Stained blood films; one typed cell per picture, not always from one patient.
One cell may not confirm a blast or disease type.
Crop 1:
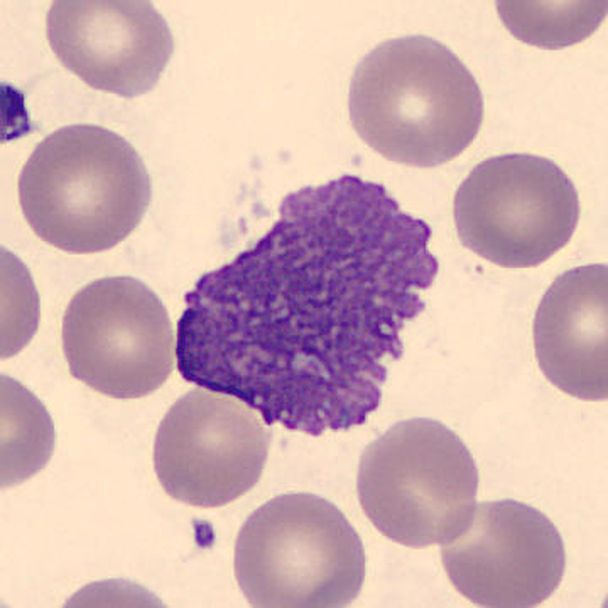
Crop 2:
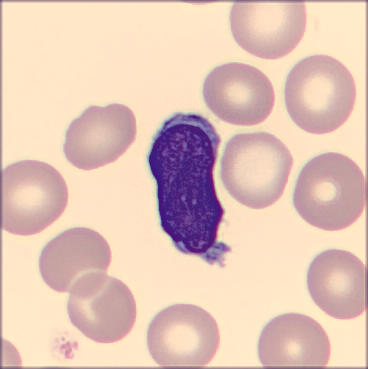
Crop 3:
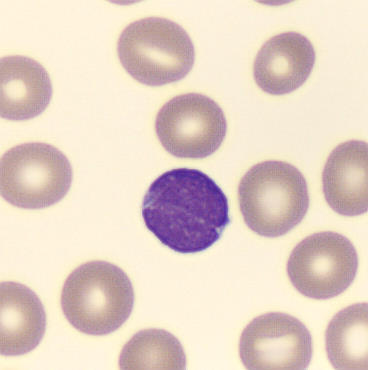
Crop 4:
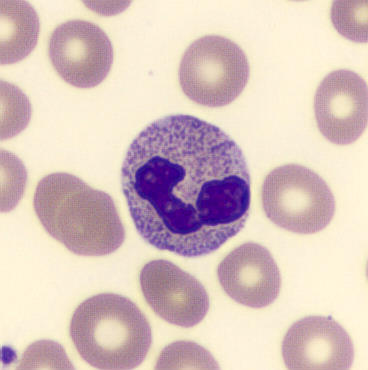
Crop 1: lysed cell
Crop 2: Sézary cell
Crop 3: follicular lymphoma cell
Crop 4: neutrophil